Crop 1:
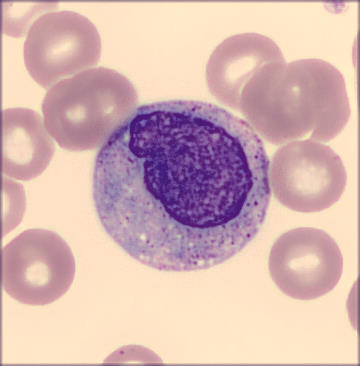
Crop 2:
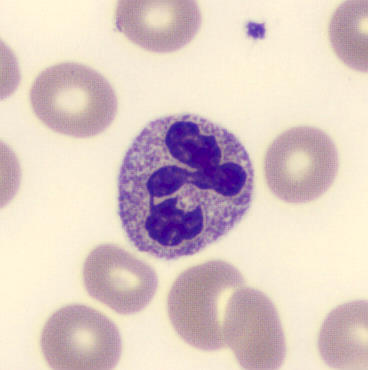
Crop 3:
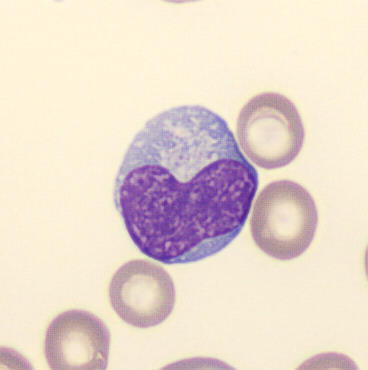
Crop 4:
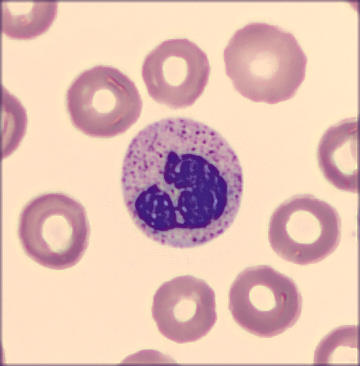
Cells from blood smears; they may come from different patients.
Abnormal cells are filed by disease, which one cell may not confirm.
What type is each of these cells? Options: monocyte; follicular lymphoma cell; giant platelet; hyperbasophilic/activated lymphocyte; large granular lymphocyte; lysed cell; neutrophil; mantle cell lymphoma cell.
Crop 1: monocyte
Crop 2: neutrophil
Crop 3: hyperbasophilic/activated lymphocyte
Crop 4: neutrophil